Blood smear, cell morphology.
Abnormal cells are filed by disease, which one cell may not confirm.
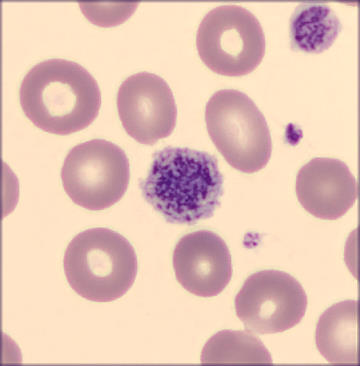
Giant platelet.